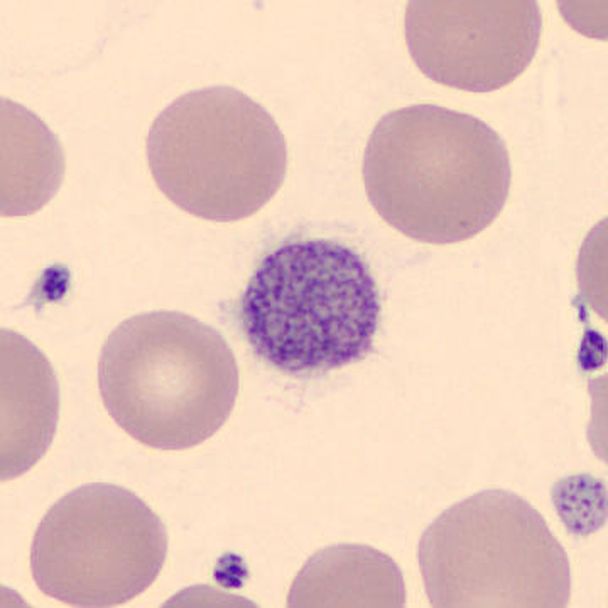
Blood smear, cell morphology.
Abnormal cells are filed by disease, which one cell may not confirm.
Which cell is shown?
Giant platelet.